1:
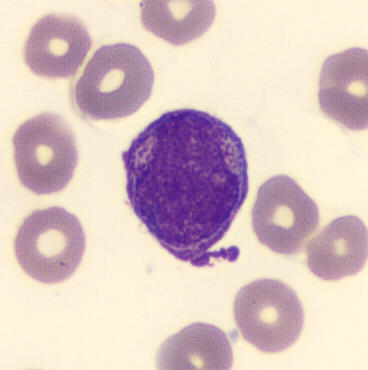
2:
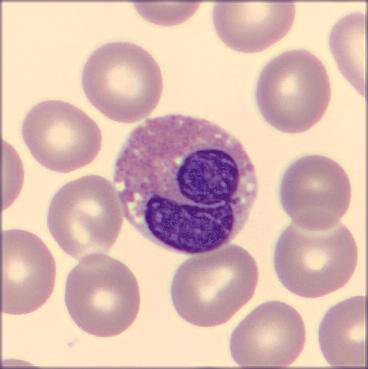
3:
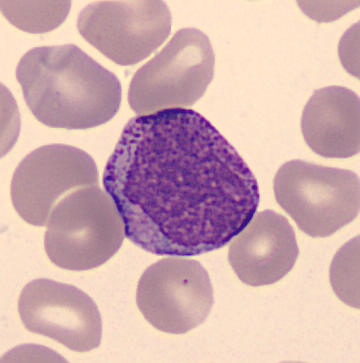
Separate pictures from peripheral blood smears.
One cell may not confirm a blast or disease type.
1: acute promyelocytic leukemia (AML-M3) cell
2: eosinophil
3: myelocyte